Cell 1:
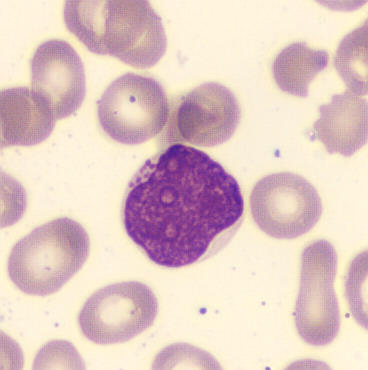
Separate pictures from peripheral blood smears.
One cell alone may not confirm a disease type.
Lymphoblast.
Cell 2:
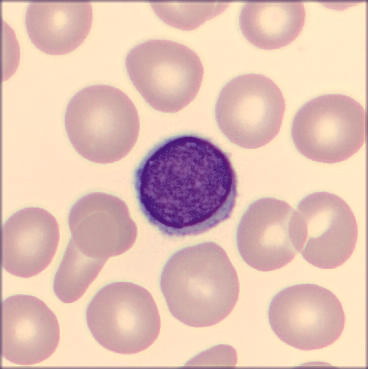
Marginal zone lymphoma cell.